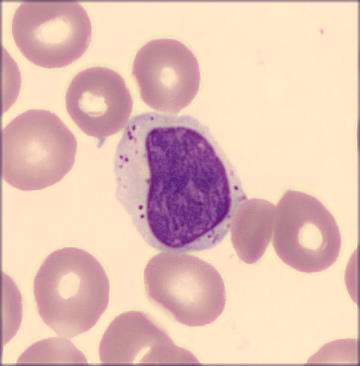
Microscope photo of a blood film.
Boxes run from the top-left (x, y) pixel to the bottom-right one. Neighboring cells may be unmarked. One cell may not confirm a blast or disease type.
Large granular lymphocyte: (110, 112) to (235, 252)